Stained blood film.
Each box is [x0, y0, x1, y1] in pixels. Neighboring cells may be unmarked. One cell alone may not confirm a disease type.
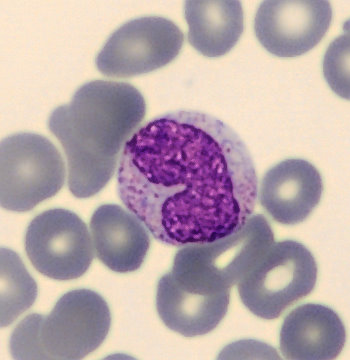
Metamyelocyte: [113, 106, 258, 246]